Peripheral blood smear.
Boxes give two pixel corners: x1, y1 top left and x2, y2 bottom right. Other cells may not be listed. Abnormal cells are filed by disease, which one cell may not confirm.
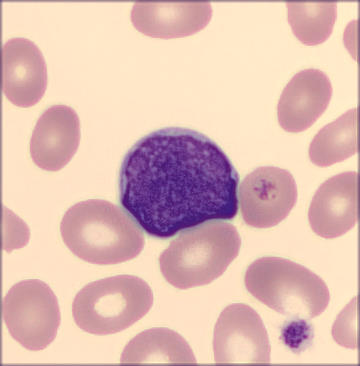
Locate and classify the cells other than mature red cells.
Lymphoblast: x1=118 y1=124 x2=239 y2=239